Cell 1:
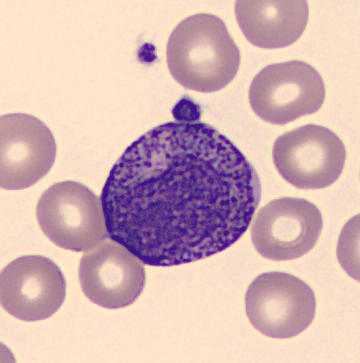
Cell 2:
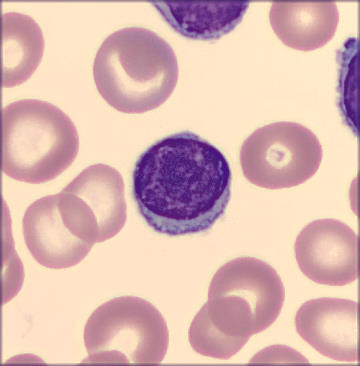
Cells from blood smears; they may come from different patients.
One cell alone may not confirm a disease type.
Cell 1: promyelocyte
Cell 2: chronic lymphocytic leukemia cell